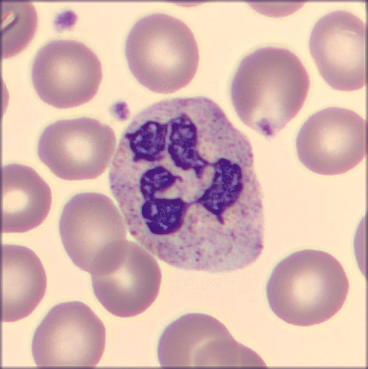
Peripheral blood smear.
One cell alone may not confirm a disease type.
Classified as a neutrophil.